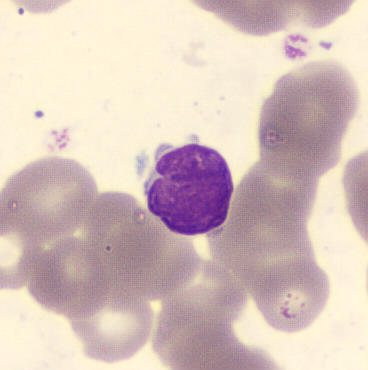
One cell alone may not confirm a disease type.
Microscope photo of a blood film.
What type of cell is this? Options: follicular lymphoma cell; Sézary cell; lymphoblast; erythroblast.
Sézary cell.